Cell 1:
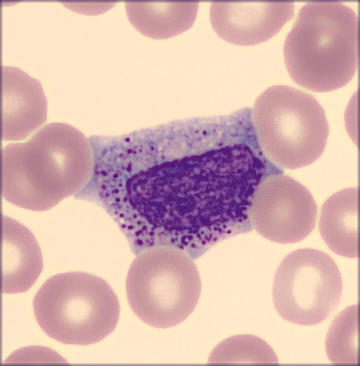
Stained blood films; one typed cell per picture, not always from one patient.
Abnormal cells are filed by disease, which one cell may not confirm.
Myelocyte.
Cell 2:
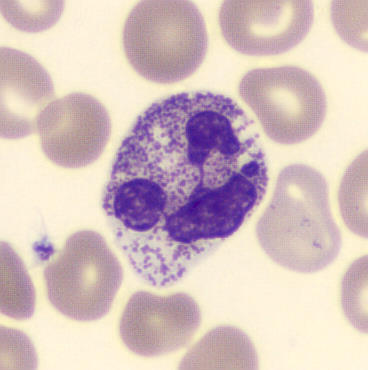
Neutrophil.
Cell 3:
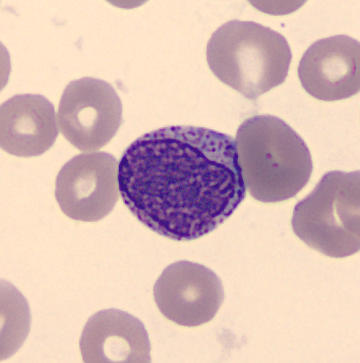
Myelocyte.
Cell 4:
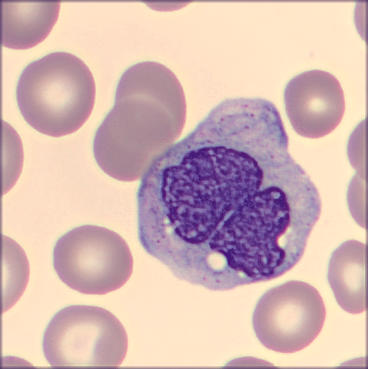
Monocyte.
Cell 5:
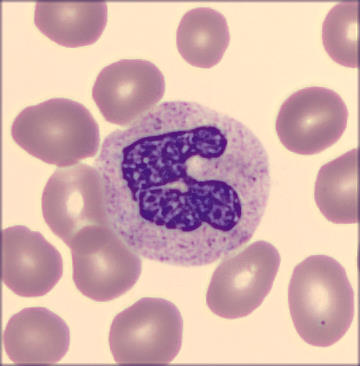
Neutrophil.
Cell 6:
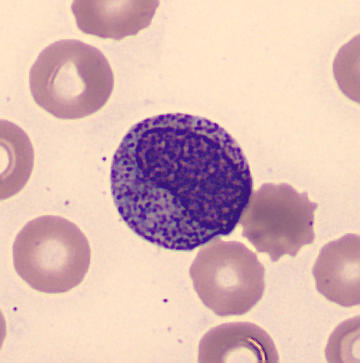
Myelocyte.
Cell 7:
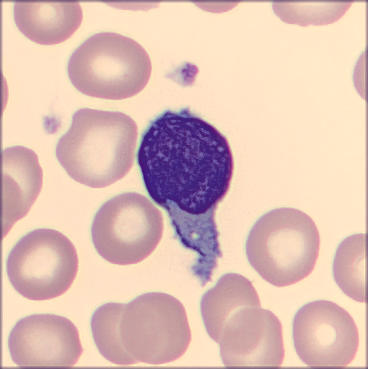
Lymphocyte.
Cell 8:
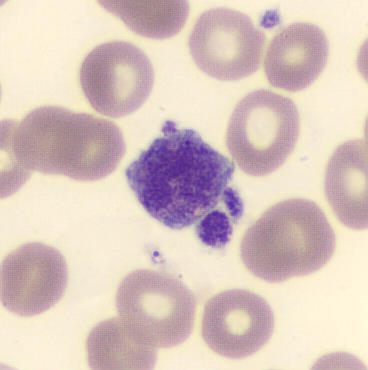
Giant platelet.